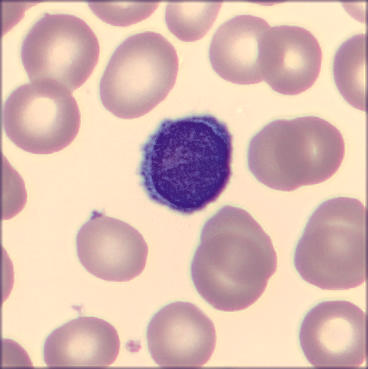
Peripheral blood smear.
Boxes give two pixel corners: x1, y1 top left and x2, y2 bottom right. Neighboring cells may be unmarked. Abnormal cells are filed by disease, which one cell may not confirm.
x1=136 y1=111 x2=234 y2=213: lymphocyte